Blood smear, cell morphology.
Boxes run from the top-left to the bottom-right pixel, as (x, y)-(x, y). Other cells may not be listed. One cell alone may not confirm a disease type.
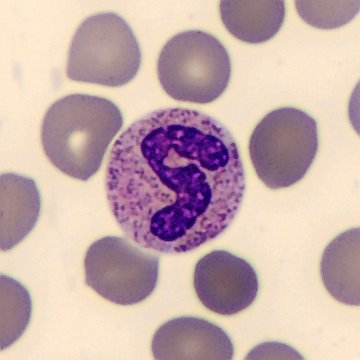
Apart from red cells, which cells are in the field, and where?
Neutrophil: (102, 103)-(248, 256)